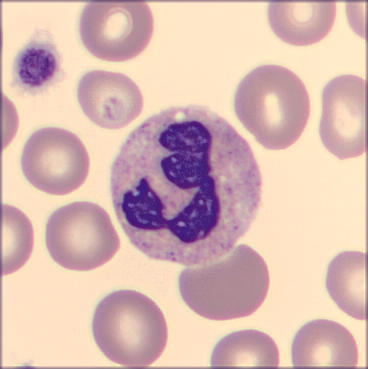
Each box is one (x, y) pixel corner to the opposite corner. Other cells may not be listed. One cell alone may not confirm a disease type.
Microscope photo of a blood film.
(108, 104) to (262, 267): neutrophil